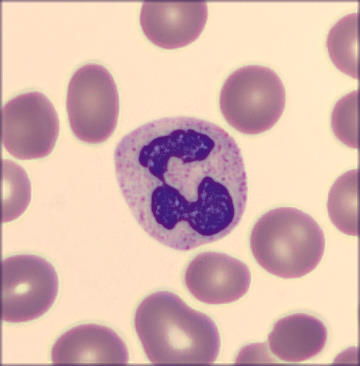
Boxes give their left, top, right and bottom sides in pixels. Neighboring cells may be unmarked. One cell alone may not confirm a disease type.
Microscope photo of a blood film.
Neutrophil: left=112, top=115, right=250, bottom=253